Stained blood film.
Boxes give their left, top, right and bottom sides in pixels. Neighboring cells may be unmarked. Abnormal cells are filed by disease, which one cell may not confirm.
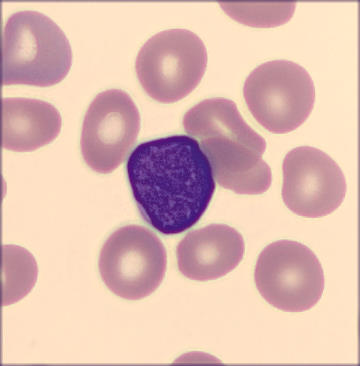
Lymphoblast: left=125, top=134, right=215, bottom=235